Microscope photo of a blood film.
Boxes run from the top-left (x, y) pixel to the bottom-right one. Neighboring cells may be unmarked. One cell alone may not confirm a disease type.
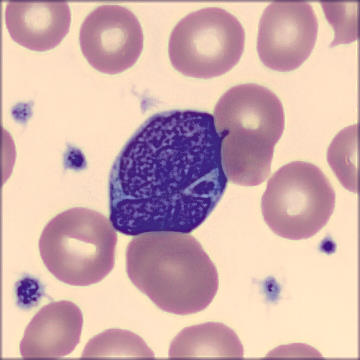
Myeloblast: (106, 106) to (229, 236)